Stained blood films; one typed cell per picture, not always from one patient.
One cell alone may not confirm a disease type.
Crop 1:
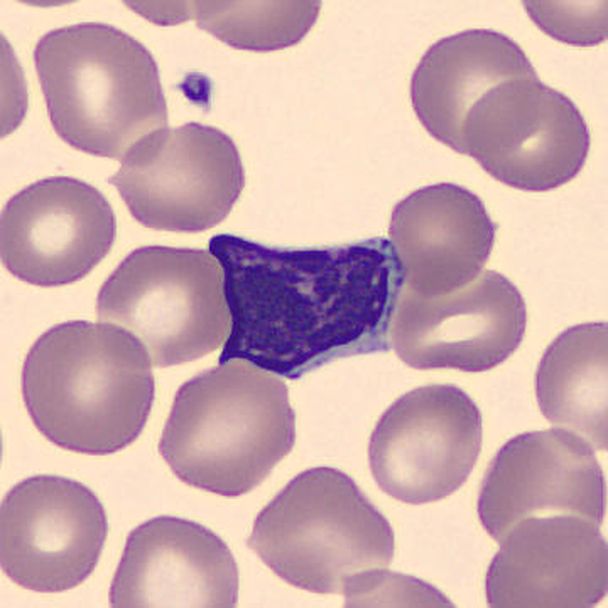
Chronic lymphocytic leukemia cell.
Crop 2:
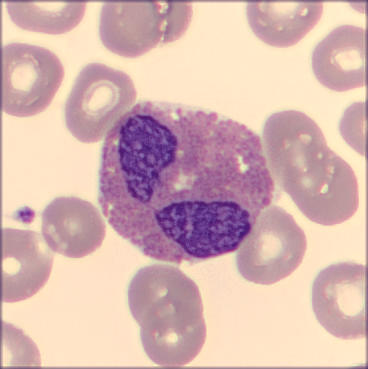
Eosinophil.